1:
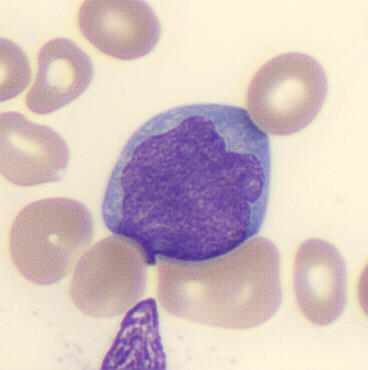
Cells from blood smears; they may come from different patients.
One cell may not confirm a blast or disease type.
Undifferentiated blast.
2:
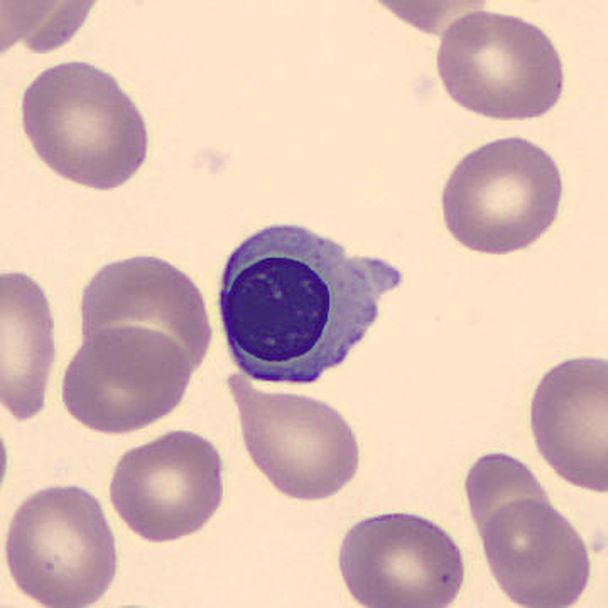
Erythroblast.